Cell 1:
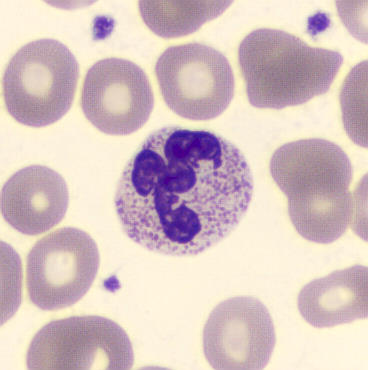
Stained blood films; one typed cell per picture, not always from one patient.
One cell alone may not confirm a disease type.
Neutrophil.
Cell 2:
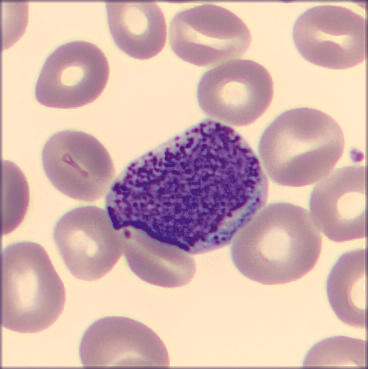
Myelocyte.
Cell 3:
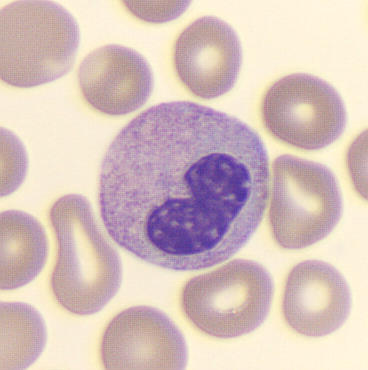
Metamyelocyte.